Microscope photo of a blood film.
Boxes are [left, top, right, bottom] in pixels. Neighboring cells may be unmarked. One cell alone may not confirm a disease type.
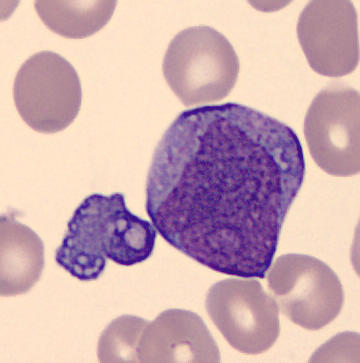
[142, 99, 306, 279]: myeloblast